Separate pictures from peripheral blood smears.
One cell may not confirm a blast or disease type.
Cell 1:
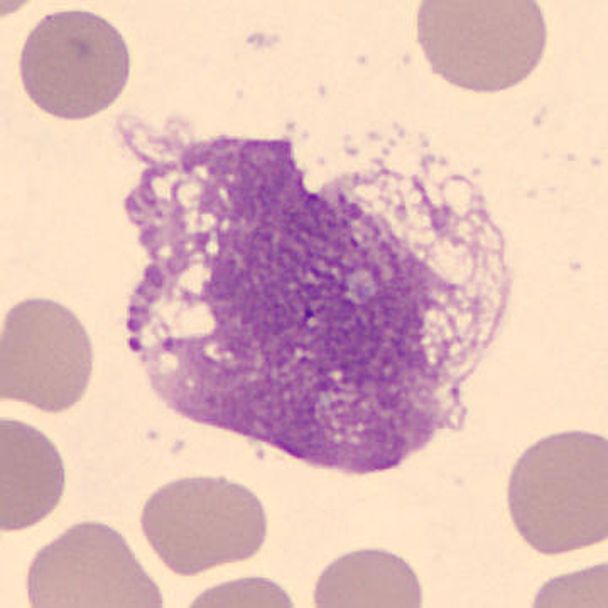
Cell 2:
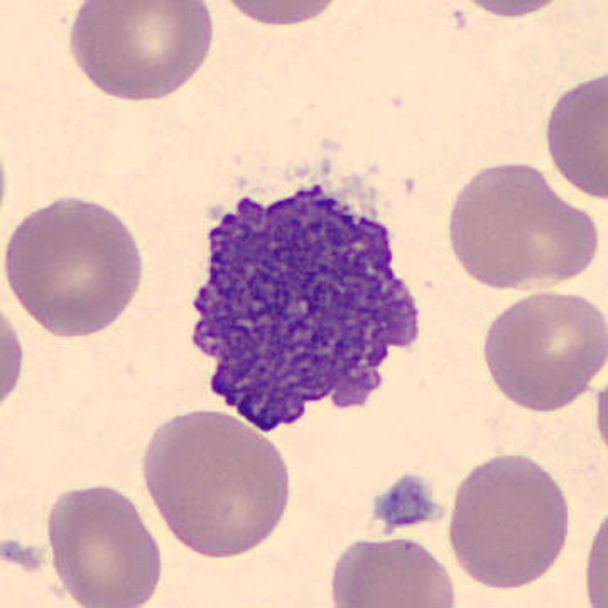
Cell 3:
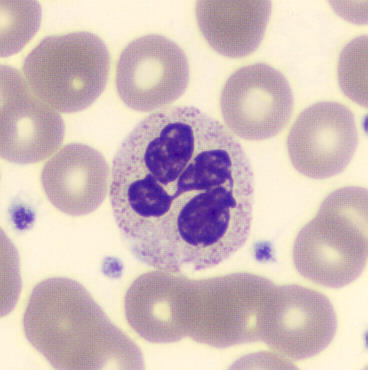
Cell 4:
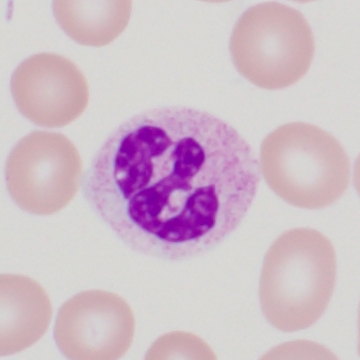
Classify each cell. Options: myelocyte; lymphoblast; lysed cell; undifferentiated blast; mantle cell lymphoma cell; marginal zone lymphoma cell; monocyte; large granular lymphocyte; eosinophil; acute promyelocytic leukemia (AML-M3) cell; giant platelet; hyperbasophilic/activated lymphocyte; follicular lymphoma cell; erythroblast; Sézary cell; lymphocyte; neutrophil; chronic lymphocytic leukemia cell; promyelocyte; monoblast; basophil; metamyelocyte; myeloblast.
Cell 1: lysed cell
Cell 2: lysed cell
Cell 3: neutrophil
Cell 4: neutrophil